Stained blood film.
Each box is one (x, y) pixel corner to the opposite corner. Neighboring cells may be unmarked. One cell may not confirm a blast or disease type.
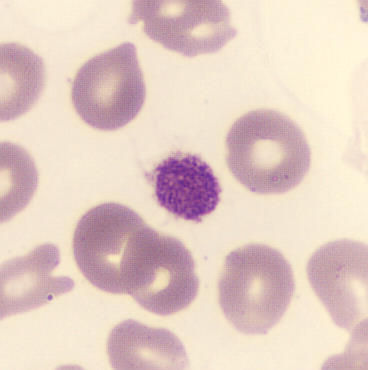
(148, 153) to (221, 221): giant platelet